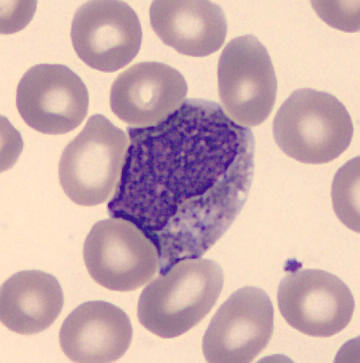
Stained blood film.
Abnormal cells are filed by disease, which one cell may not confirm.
Cell type: myelocyte.